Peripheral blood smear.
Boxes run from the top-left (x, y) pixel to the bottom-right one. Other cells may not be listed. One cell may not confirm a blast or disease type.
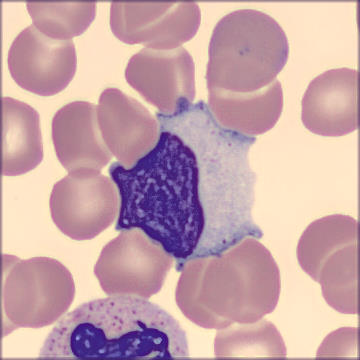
Large granular lymphocyte: (110, 101) to (260, 264)